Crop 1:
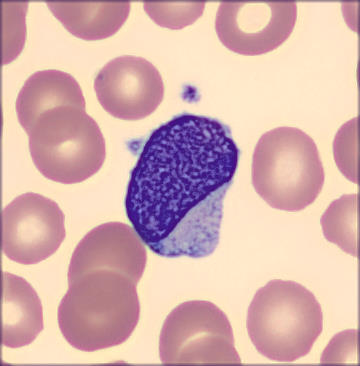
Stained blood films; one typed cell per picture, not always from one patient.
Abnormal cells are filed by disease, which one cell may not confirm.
Myeloblast.
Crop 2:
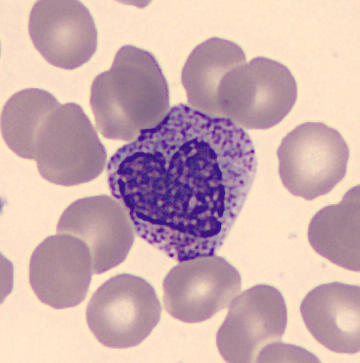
Metamyelocyte.
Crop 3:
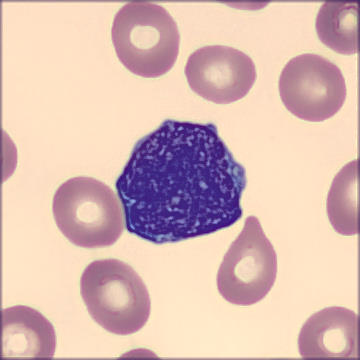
Undifferentiated blast.